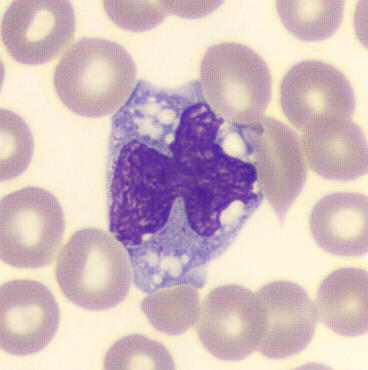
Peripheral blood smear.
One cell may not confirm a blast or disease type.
Monocyte.